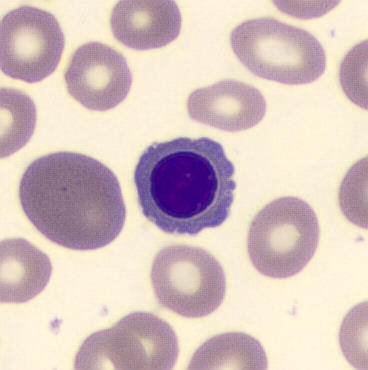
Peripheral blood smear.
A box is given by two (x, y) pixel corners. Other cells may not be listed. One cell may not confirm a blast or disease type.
Erythroblast: (133, 133)-(237, 237)